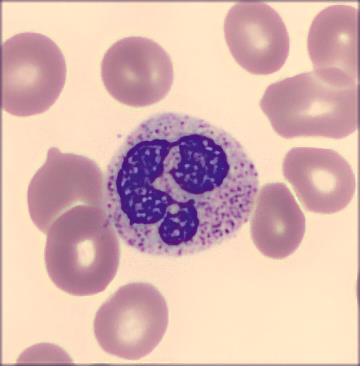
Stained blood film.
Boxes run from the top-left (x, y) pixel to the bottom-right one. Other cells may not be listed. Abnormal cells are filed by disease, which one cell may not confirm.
(104, 110) to (258, 259): neutrophil